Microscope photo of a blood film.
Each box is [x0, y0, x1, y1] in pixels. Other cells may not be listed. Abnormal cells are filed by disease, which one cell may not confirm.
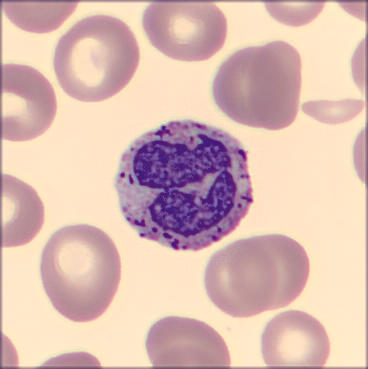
Basophil: [113, 117, 253, 254]